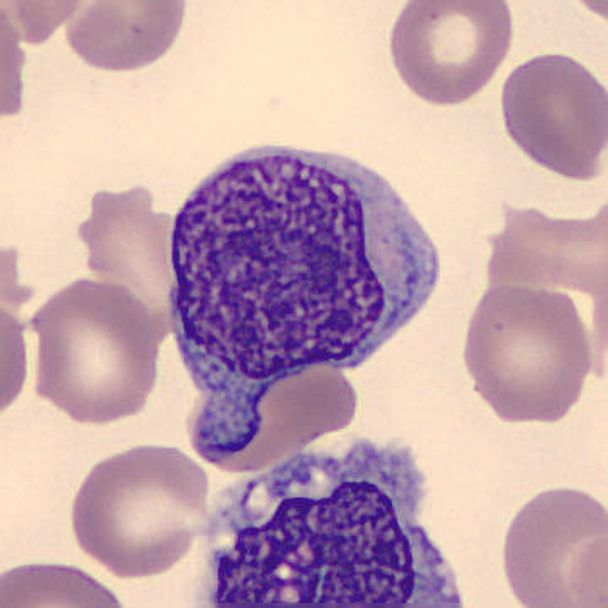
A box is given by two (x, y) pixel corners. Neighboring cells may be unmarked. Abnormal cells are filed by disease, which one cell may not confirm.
Blood smear, cell morphology.
Monoblast: (166, 143)-(436, 407)